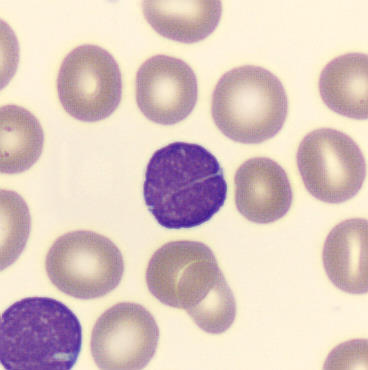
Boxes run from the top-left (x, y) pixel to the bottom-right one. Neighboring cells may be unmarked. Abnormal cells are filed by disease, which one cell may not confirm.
Peripheral blood smear.
Follicular lymphoma cell: (141, 137) to (228, 230)